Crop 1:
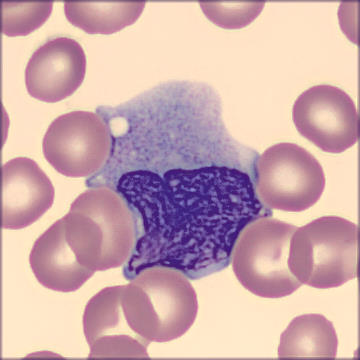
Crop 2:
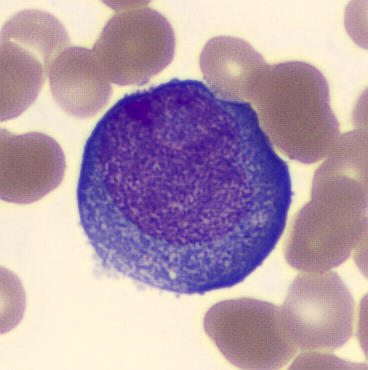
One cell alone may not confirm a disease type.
Separate pictures from peripheral blood smears.
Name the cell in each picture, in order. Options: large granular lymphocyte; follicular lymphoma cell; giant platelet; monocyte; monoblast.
Crop 1: monocyte
Crop 2: monoblast